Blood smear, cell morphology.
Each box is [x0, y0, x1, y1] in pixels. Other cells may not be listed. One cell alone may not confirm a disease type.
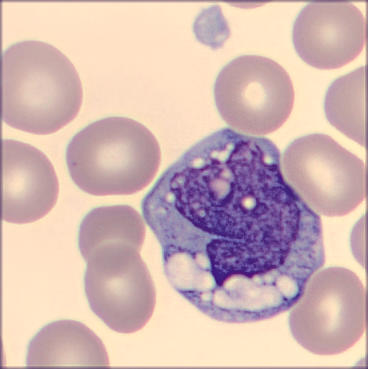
Monocyte: [142, 126, 324, 323]